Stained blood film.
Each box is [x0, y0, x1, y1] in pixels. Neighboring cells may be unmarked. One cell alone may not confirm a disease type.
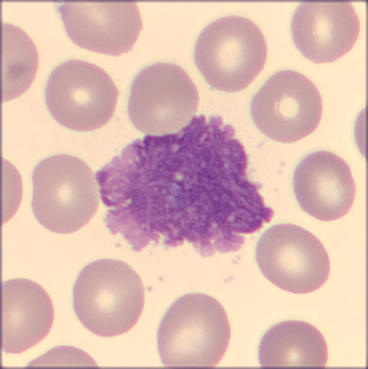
[93, 114, 269, 257]: lysed cell